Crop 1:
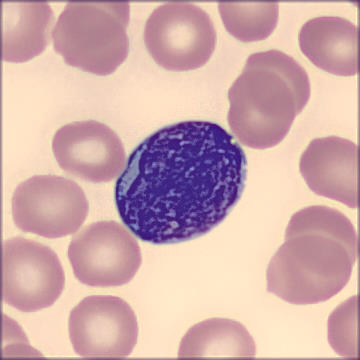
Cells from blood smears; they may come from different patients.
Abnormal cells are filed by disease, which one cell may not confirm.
Undifferentiated blast.
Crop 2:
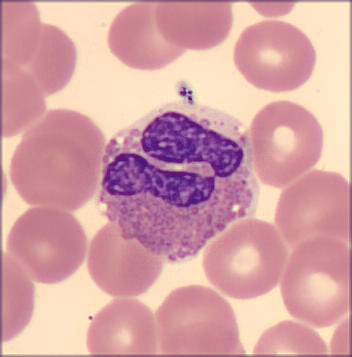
Eosinophil.
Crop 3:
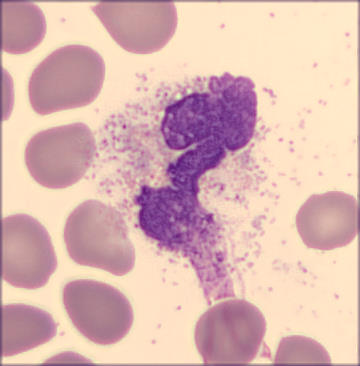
Lysed cell.